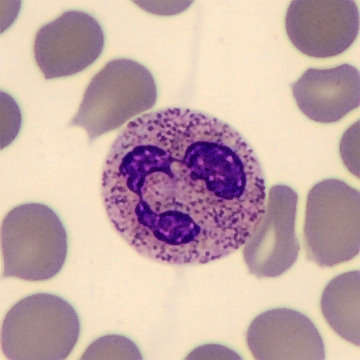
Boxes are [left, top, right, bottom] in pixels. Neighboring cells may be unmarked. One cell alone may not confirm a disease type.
Peripheral blood smear.
[96, 104, 269, 267]: neutrophil